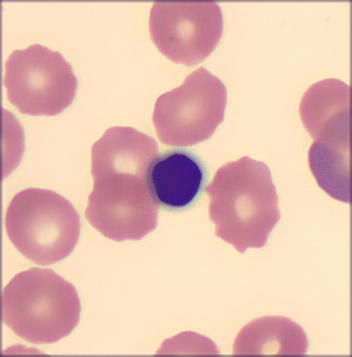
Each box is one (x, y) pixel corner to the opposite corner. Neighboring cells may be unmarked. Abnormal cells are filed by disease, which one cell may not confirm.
Peripheral blood smear.
Erythroblast: (144, 151) to (205, 211)